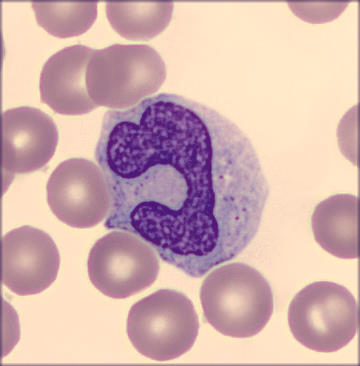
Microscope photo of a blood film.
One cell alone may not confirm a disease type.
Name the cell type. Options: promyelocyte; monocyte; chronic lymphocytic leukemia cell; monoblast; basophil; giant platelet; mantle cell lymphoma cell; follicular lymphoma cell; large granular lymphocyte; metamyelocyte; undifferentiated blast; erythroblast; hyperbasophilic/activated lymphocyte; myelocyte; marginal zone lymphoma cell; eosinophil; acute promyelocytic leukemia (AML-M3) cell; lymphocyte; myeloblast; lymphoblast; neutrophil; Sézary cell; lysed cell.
The cell is a monocyte.